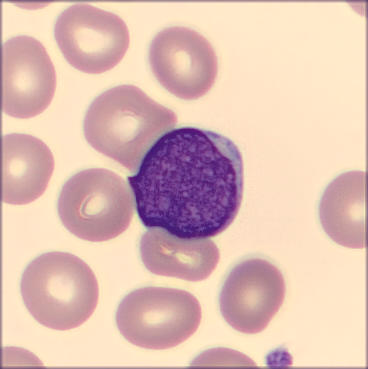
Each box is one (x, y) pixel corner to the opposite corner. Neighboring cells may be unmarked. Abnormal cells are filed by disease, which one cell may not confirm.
Stained blood film.
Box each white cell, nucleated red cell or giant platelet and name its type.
Lymphoblast: (128, 124) to (245, 243)